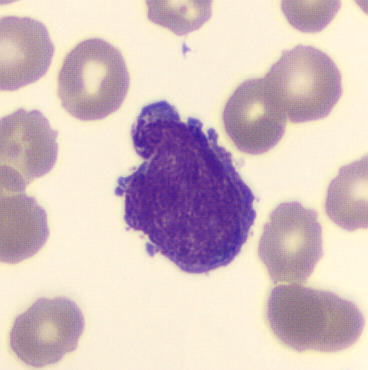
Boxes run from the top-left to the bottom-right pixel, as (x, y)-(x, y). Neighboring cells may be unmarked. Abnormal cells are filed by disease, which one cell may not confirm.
Peripheral blood smear.
(114, 103)-(259, 276): acute promyelocytic leukemia (AML-M3) cell